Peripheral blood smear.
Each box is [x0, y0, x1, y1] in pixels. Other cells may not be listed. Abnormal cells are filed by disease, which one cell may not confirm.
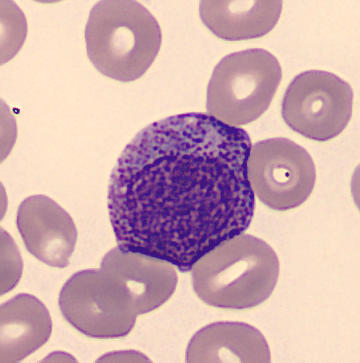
Promyelocyte: [104, 110, 257, 271]